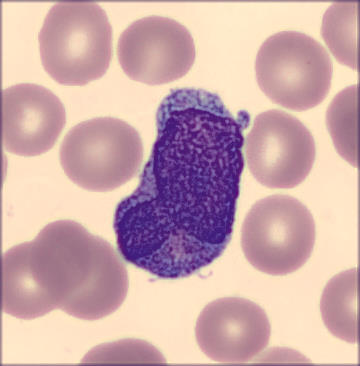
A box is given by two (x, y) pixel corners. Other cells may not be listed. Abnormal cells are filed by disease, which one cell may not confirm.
Stained blood film.
Acute promyelocytic leukemia (AML-M3) cell: (113, 89)-(247, 282)